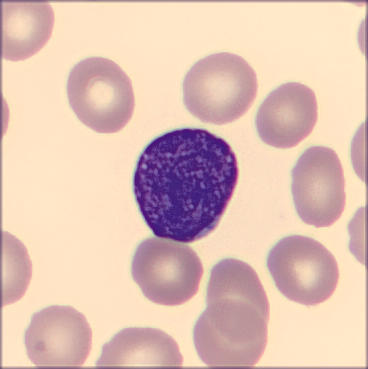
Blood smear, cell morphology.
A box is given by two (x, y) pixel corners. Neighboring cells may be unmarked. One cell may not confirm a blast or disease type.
(130, 124)-(240, 243): lymphoblast